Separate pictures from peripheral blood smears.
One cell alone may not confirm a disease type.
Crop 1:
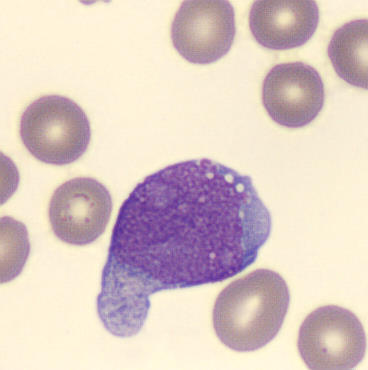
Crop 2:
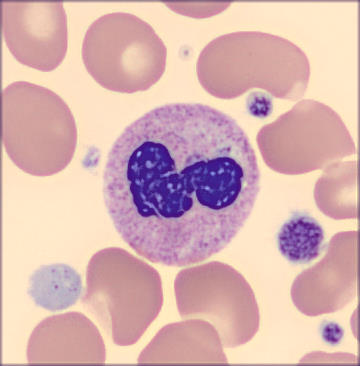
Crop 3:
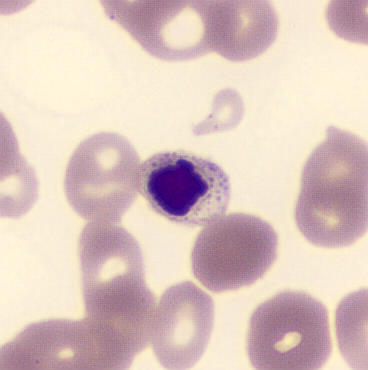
Crop 1: undifferentiated blast
Crop 2: neutrophil
Crop 3: erythroblast